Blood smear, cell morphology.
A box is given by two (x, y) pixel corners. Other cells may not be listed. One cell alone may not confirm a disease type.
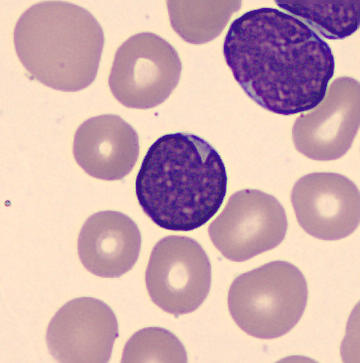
Lymphoblast: (134, 130)-(228, 231)
Lymphoblast: (221, 4)-(333, 116)